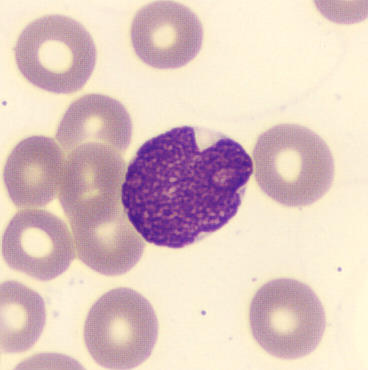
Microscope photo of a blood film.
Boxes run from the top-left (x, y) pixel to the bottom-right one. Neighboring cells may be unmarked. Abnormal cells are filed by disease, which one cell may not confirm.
Myeloblast: (121, 122) to (254, 251)